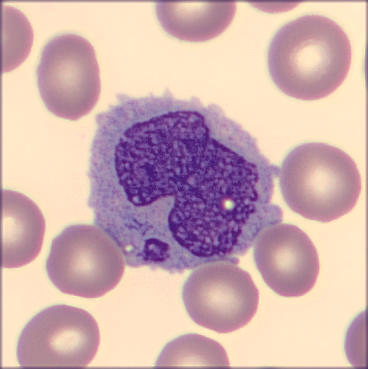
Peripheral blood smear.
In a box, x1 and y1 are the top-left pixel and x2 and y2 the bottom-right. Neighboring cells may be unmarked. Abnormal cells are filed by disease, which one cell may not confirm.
Monocyte: x1=85 y1=87 x2=278 y2=278